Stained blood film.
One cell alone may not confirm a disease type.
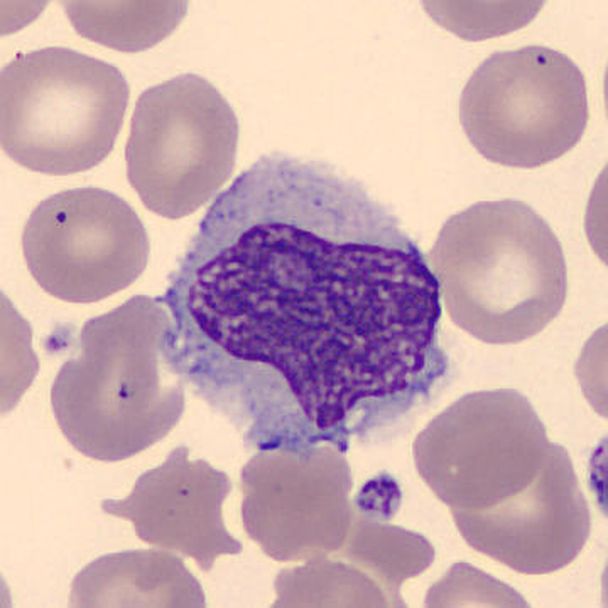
Classified as a marginal zone lymphoma cell.